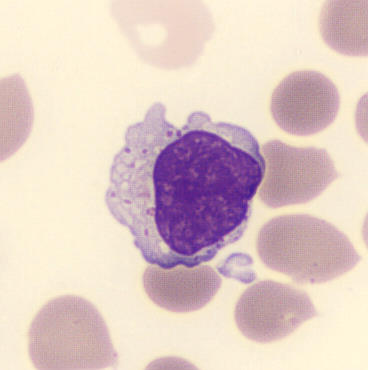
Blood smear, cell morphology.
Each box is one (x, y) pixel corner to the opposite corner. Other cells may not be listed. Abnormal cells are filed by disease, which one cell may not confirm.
(105, 106) to (265, 271): large granular lymphocyte